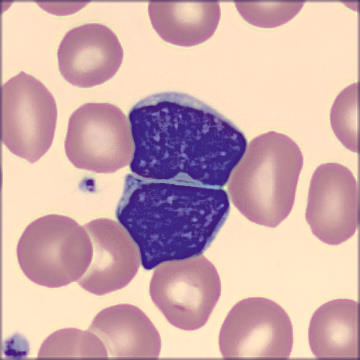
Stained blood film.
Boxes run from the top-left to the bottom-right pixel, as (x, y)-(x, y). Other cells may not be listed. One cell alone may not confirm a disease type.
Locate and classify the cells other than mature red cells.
Chronic lymphocytic leukemia cell: (118, 177)-(234, 267)
Chronic lymphocytic leukemia cell: (119, 84)-(245, 249)